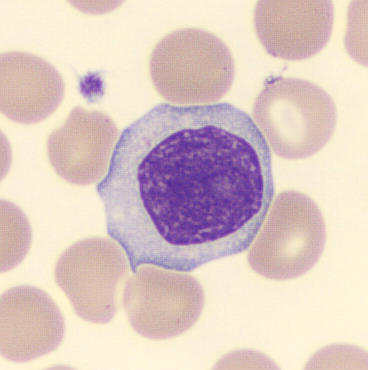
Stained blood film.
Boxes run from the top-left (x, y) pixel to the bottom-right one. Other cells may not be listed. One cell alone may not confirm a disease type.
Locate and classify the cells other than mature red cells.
Hyperbasophilic/activated lymphocyte: (96, 99) to (276, 276)